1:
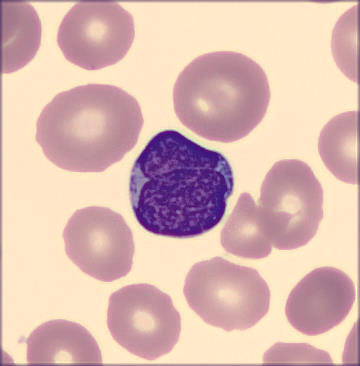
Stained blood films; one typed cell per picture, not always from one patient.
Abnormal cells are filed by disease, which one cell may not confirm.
Follicular lymphoma cell.
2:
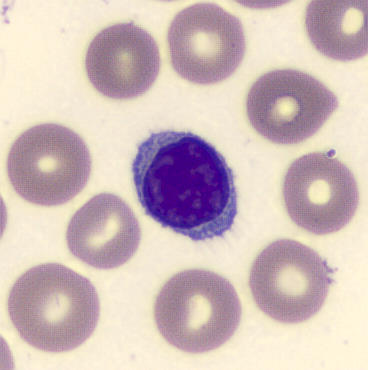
Lymphocyte.
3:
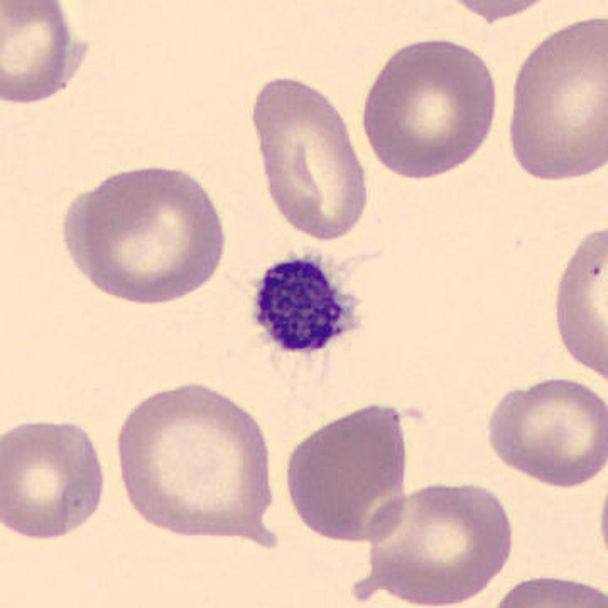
Giant platelet.